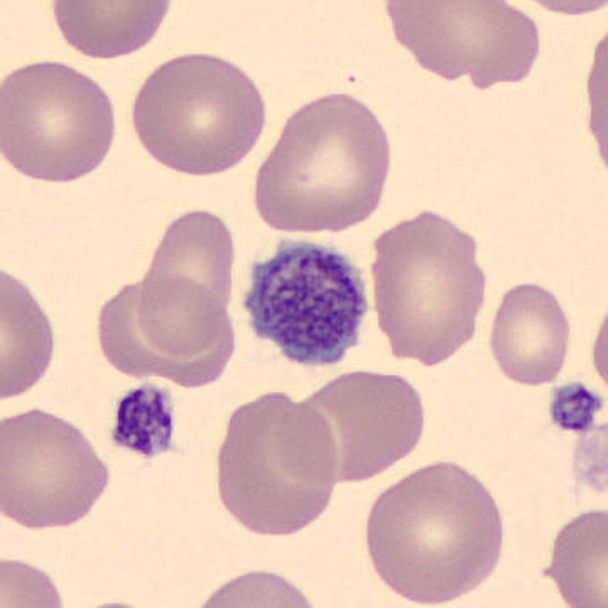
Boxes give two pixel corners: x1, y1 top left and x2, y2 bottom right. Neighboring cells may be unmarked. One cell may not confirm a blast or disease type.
Stained blood film.
Giant platelet: x1=246 y1=236 x2=368 y2=366